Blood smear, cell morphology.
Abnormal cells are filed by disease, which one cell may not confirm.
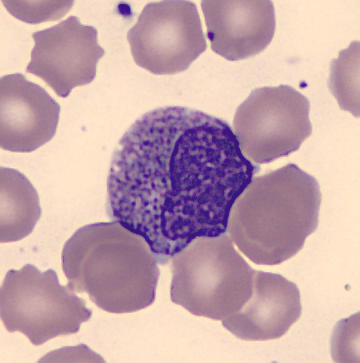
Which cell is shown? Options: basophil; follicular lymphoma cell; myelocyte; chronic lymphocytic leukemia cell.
Myelocyte.